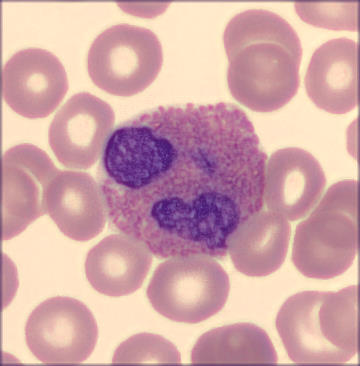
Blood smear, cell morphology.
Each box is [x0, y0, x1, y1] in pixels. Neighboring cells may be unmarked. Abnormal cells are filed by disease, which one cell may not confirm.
Eosinophil: [98, 99, 267, 258]